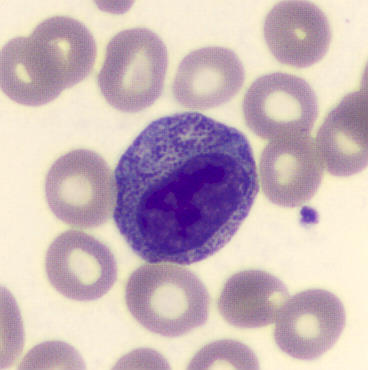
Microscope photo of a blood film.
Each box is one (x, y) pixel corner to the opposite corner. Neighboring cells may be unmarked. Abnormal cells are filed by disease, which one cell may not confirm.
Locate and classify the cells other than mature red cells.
Promyelocyte: (107, 109) to (262, 268)